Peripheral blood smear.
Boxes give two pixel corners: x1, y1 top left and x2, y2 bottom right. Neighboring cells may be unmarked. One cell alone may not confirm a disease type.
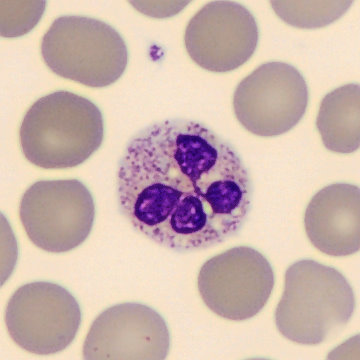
x1=114 y1=115 x2=254 y2=255: neutrophil